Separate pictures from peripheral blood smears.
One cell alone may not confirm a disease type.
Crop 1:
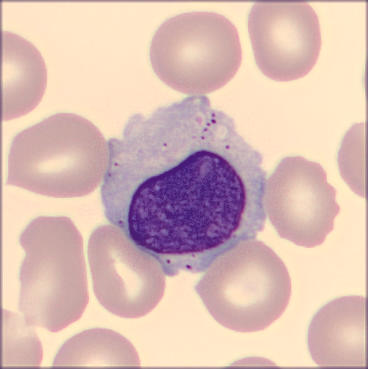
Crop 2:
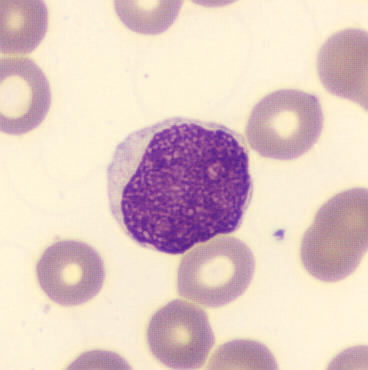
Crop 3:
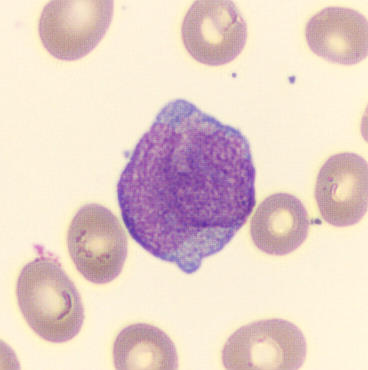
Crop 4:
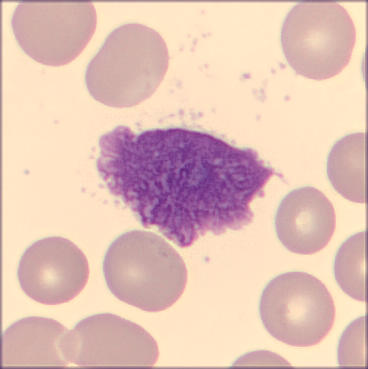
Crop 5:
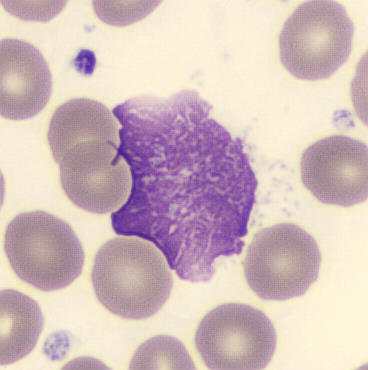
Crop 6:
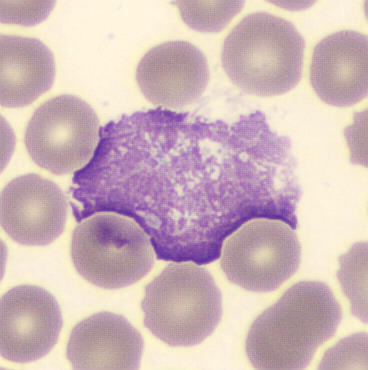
Crop 1: large granular lymphocyte
Crop 2: myeloblast
Crop 3: acute promyelocytic leukemia (AML-M3) cell
Crop 4: lysed cell
Crop 5: lysed cell
Crop 6: lysed cell